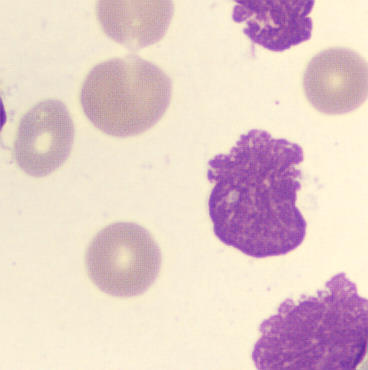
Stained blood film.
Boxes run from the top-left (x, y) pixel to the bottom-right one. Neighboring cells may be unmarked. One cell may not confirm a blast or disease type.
(203, 125) to (308, 260): lysed cell
(248, 270) to (368, 370): lysed cell